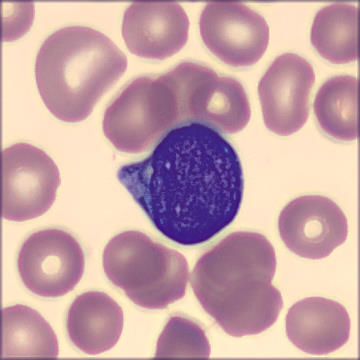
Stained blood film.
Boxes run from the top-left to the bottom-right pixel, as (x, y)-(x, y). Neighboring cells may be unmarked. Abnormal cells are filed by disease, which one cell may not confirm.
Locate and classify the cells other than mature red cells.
Lymphoblast: (119, 120)-(248, 246)